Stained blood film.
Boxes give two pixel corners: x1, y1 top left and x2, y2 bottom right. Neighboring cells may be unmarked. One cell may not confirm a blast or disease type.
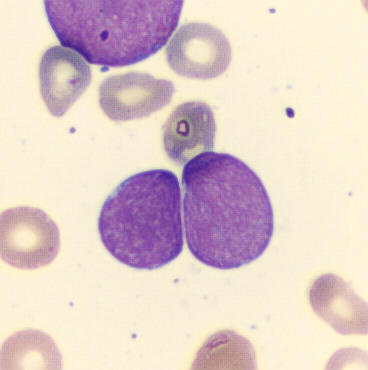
Lymphoblast: x1=94 y1=165 x2=185 y2=271
Lymphoblast: x1=181 y1=150 x2=276 y2=272